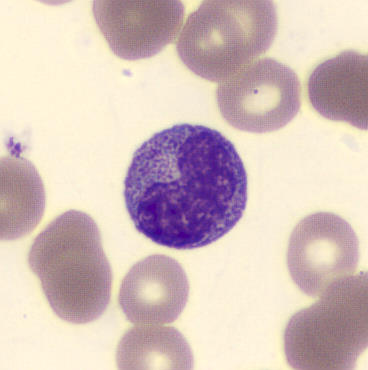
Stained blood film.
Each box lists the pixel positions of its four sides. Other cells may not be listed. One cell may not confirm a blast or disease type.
left=121, top=119, right=252, bottom=252: metamyelocyte